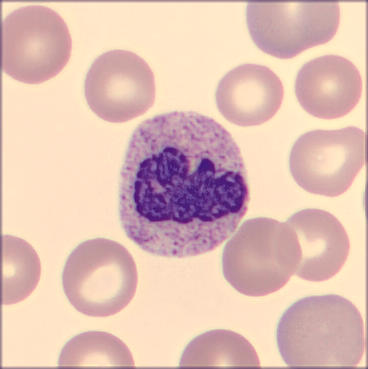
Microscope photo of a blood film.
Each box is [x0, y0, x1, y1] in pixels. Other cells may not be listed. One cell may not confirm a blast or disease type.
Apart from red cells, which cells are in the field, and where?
Neutrophil: [116, 107, 250, 258]